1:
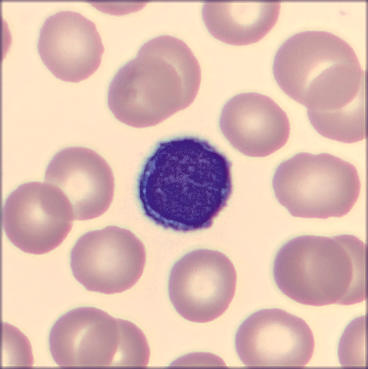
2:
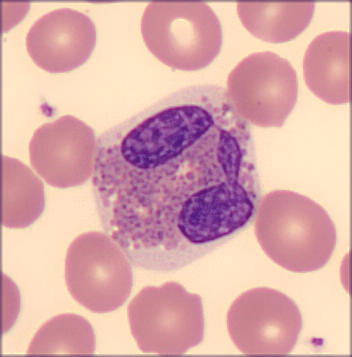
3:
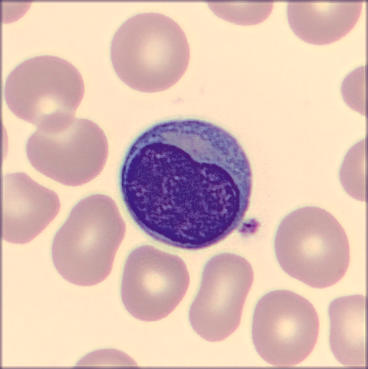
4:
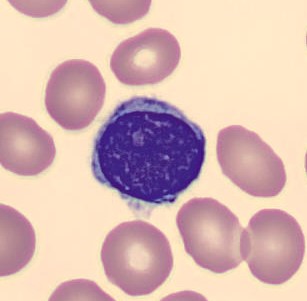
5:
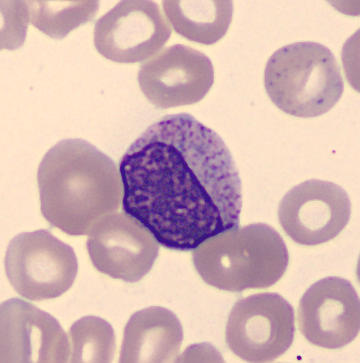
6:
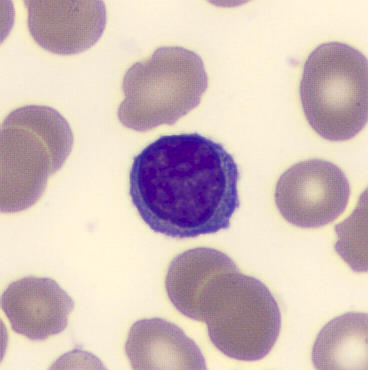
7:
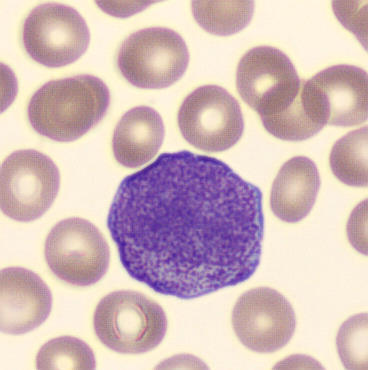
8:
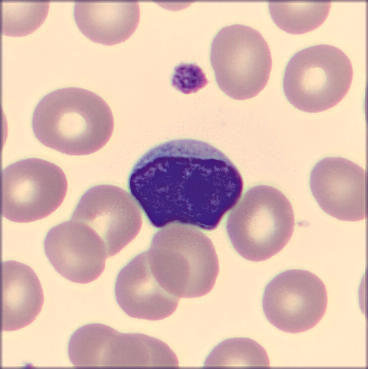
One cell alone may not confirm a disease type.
Stained blood films; one typed cell per picture, not always from one patient.
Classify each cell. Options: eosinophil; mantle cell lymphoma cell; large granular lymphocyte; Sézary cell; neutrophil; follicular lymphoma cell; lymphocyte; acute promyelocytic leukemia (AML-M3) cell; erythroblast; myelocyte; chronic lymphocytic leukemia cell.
1: lymphocyte
2: eosinophil
3: chronic lymphocytic leukemia cell
4: mantle cell lymphoma cell
5: myelocyte
6: lymphocyte
7: acute promyelocytic leukemia (AML-M3) cell
8: chronic lymphocytic leukemia cell